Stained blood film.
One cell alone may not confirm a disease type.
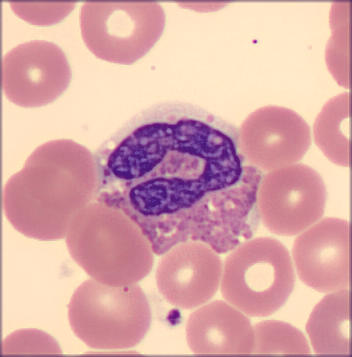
Cell type: eosinophil.